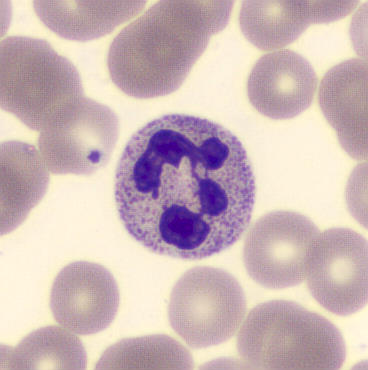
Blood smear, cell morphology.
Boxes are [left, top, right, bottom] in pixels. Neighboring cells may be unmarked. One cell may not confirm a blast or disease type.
Neutrophil: [113, 110, 259, 262]